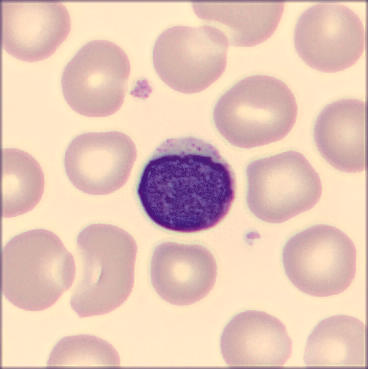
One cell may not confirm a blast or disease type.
Stained blood film.
Classified as a large granular lymphocyte.